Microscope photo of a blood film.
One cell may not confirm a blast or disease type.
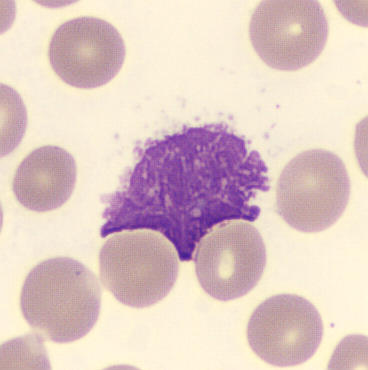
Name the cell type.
The cell is a lysed cell.